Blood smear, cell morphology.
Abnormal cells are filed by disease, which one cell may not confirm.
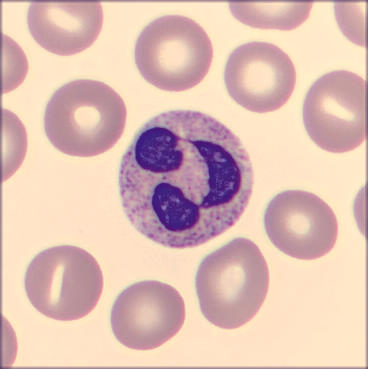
This is a neutrophil.